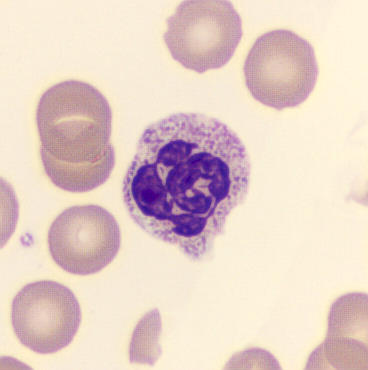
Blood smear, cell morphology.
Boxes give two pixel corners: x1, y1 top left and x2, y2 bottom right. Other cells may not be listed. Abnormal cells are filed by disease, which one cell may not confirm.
x1=121 y1=107 x2=253 y2=261: neutrophil